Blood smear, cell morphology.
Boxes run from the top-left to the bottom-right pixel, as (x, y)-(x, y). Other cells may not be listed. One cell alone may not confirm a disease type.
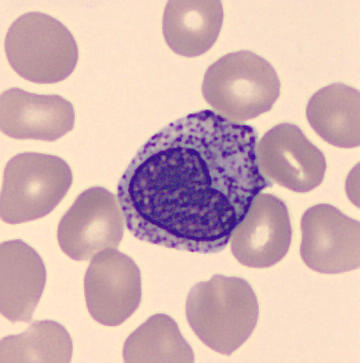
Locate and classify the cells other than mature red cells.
Metamyelocyte: (115, 106)-(267, 255)